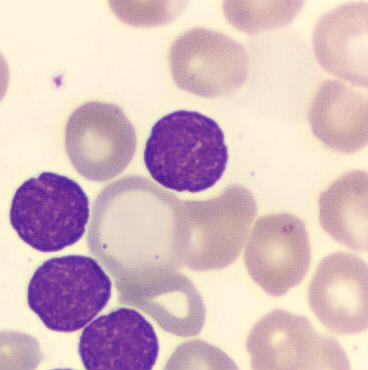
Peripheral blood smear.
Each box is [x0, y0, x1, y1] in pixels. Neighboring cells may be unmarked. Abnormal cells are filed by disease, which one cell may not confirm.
Follicular lymphoma cell: [7, 171, 90, 253]
Follicular lymphoma cell: [143, 107, 230, 194]